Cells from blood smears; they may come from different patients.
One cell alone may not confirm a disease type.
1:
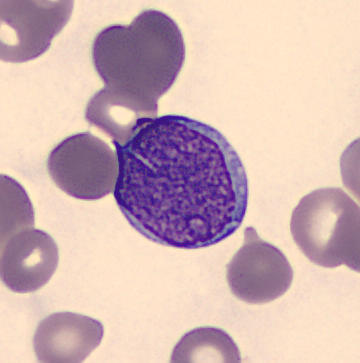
Lymphoblast.
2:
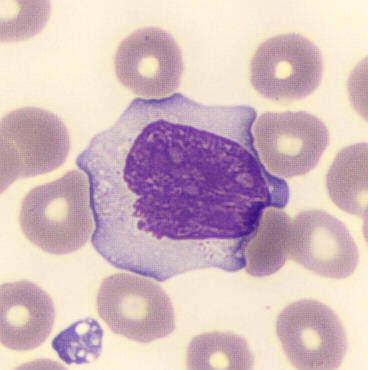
Hyperbasophilic/activated lymphocyte.
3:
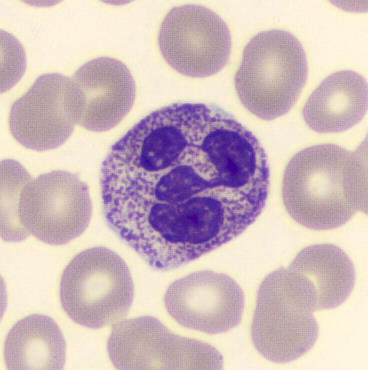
Neutrophil.